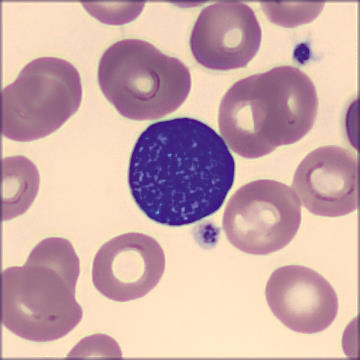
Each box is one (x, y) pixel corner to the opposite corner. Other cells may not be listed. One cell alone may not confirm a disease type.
Blood smear, cell morphology.
(127, 115) to (236, 225): undifferentiated blast